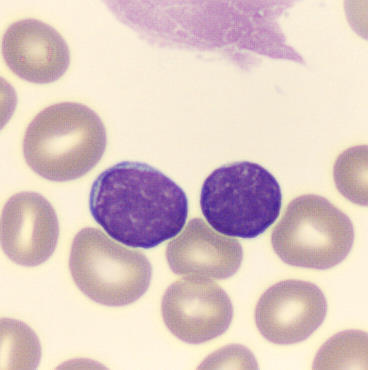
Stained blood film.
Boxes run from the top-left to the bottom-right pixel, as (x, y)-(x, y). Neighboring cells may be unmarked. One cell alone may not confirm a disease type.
(88, 157)-(188, 249): follicular lymphoma cell
(196, 158)-(284, 239): follicular lymphoma cell